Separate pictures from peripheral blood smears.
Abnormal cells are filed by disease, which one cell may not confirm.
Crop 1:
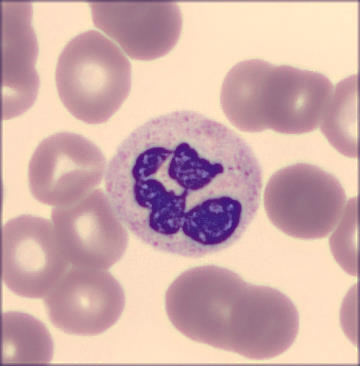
Neutrophil.
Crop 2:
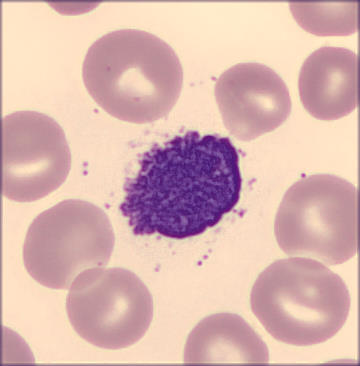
Lysed cell.